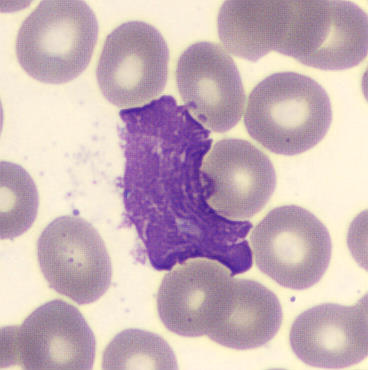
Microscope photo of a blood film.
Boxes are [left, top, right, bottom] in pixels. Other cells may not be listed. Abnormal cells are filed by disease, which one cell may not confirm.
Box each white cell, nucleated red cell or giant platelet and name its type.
Lysed cell: [112, 92, 244, 272]